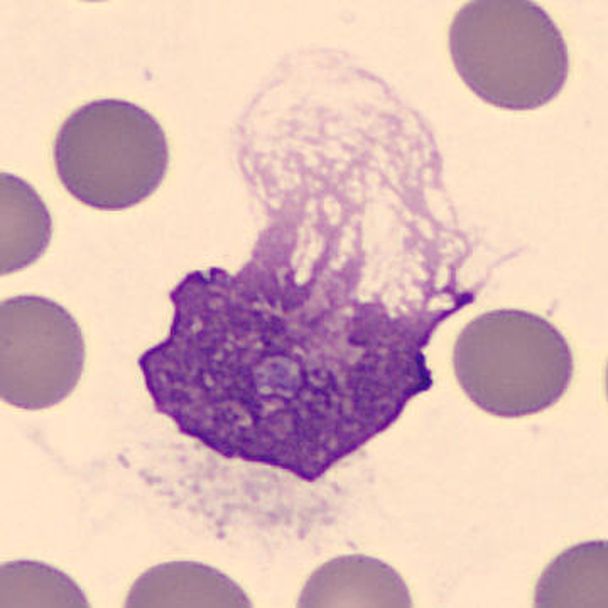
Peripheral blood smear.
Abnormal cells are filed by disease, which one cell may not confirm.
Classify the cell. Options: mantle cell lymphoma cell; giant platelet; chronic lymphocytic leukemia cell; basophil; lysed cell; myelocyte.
Lysed cell.